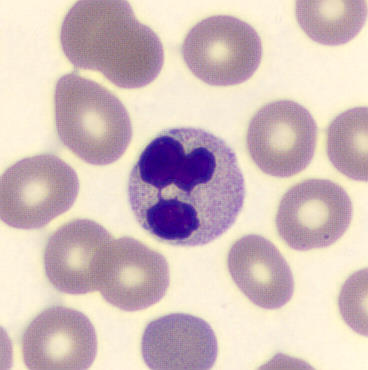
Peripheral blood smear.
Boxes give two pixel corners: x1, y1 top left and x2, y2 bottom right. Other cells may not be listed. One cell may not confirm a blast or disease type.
Neutrophil: x1=126 y1=123 x2=246 y2=248